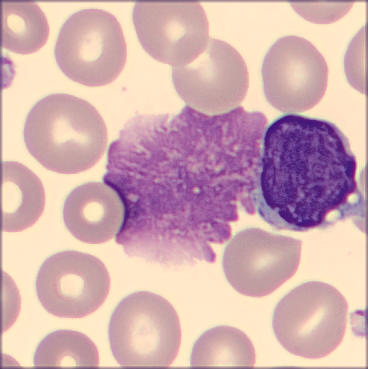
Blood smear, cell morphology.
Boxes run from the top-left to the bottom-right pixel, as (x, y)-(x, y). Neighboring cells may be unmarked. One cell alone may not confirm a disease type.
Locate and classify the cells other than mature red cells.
Lysed cell: (101, 104)-(261, 267)
Marginal zone lymphoma cell: (270, 102)-(355, 235)